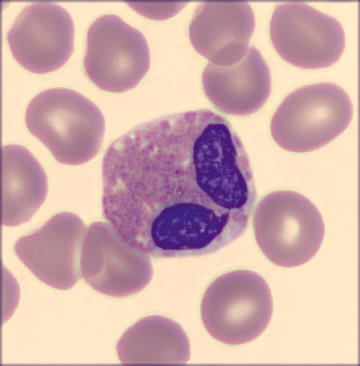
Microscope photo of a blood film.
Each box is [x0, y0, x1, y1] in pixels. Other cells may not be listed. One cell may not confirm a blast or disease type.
Eosinophil: [98, 108, 256, 260]